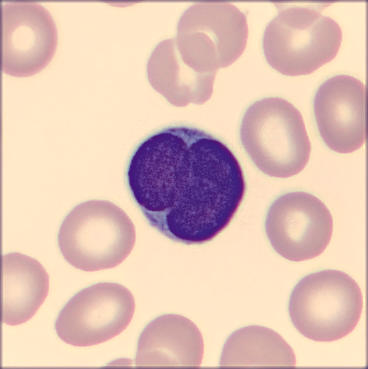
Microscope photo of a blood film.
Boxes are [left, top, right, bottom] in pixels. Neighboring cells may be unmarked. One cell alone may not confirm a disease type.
Sézary cell: [125, 122, 246, 244]